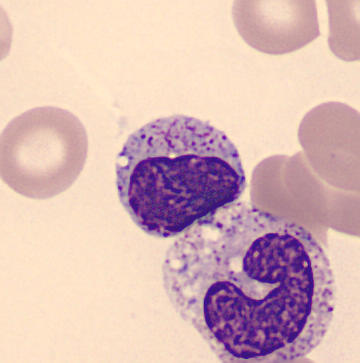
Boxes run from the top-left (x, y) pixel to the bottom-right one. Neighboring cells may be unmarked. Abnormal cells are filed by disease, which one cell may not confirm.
Blood smear, cell morphology.
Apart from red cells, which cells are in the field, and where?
Metamyelocyte: (111, 112) to (247, 240)
Metamyelocyte: (163, 202) to (336, 361)